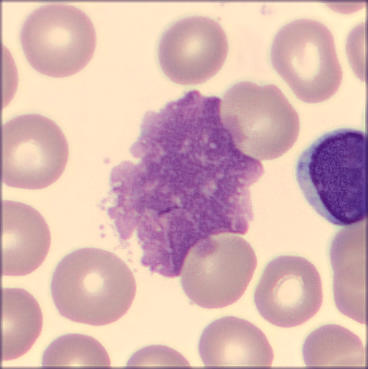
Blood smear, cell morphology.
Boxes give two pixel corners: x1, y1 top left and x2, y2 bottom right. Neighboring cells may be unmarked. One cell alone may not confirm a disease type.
Lysed cell: x1=104 y1=92 x2=260 y2=280
Marginal zone lymphoma cell: x1=287 y1=111 x2=364 y2=210